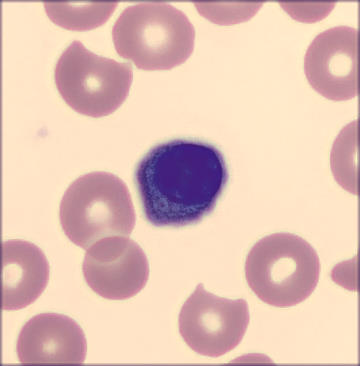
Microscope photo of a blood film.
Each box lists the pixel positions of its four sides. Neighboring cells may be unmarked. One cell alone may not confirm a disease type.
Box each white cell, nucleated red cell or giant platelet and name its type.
Erythroblast: left=134, top=134, right=228, bottom=228